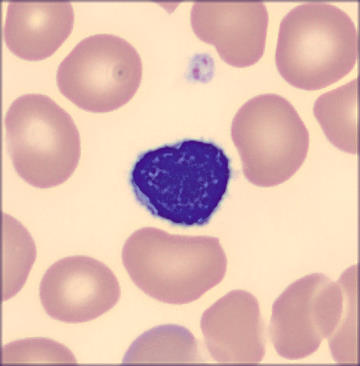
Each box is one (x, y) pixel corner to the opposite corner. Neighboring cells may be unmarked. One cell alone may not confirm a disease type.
Blood smear, cell morphology.
(127, 134) to (232, 229): lymphocyte